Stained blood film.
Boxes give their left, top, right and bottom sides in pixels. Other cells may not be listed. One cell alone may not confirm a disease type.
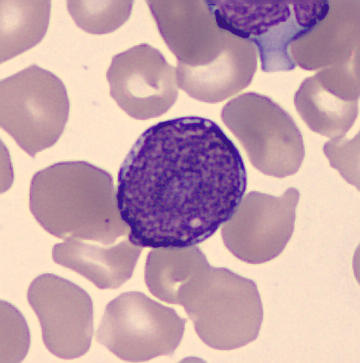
Undifferentiated blast: left=115, top=114, right=246, bottom=248